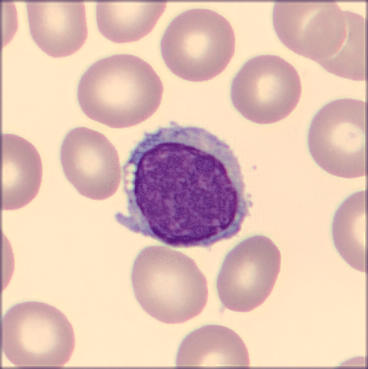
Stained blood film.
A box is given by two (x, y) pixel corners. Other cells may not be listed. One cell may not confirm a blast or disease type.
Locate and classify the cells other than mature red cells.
Lymphocyte: (120, 122)-(249, 249)